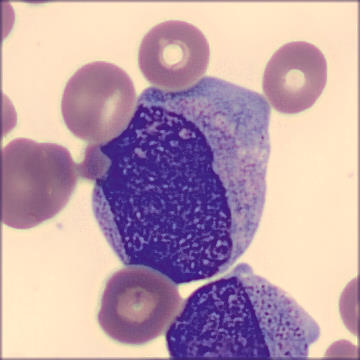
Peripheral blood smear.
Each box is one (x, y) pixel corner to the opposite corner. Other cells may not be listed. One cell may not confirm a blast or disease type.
(84, 77) to (269, 287): acute promyelocytic leukemia (AML-M3) cell
(149, 268) to (308, 360): acute promyelocytic leukemia (AML-M3) cell